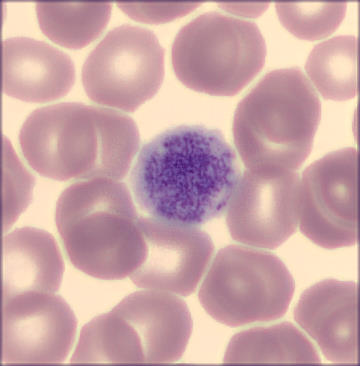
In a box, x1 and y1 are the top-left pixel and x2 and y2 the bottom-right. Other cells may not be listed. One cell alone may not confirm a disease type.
Microscope photo of a blood film.
x1=133 y1=123 x2=236 y2=224: giant platelet